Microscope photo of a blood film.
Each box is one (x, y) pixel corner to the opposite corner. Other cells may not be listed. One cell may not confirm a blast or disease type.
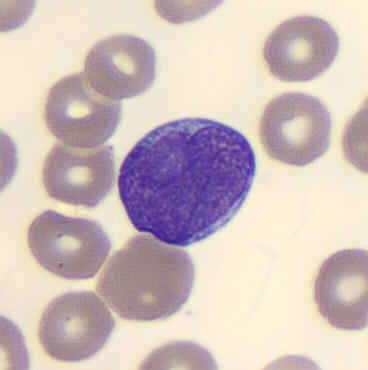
Myeloblast: (115, 111) to (259, 250)